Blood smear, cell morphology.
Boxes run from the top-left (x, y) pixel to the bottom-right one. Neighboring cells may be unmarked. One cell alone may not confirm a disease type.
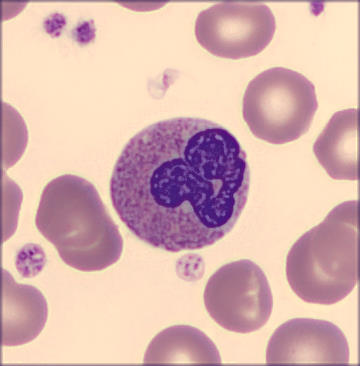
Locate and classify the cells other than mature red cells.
Eosinophil: (108, 116) to (252, 254)